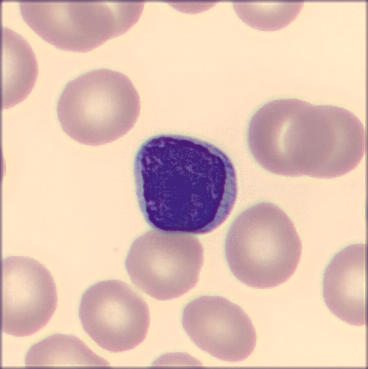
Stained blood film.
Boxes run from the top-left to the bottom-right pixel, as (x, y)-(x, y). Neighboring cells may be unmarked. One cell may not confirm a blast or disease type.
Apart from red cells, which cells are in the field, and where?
Chronic lymphocytic leukemia cell: (131, 132)-(239, 235)